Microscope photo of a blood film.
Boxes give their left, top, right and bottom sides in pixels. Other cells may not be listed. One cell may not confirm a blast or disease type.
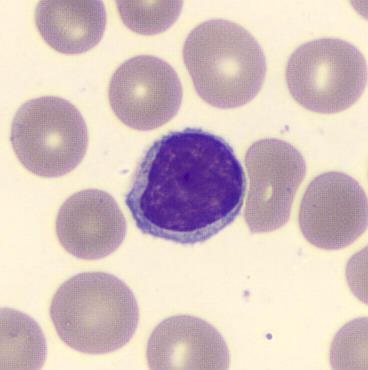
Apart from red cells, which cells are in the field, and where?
Chronic lymphocytic leukemia cell: left=124, top=125, right=246, bottom=247